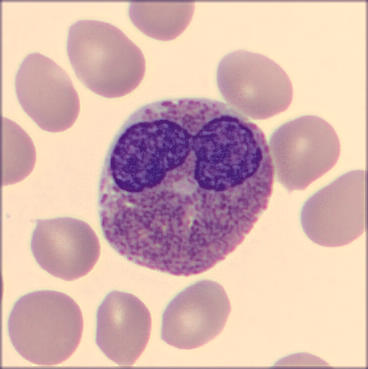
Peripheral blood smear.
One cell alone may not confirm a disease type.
Eosinophil.